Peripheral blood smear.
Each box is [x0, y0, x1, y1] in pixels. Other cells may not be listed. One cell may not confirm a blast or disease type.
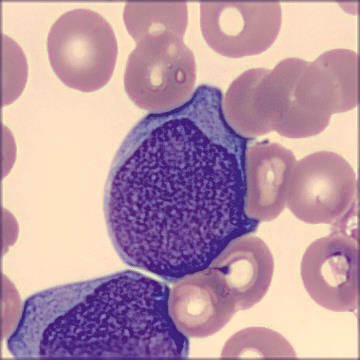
[20, 270, 231, 360]: undifferentiated blast
[102, 85, 258, 282]: undifferentiated blast